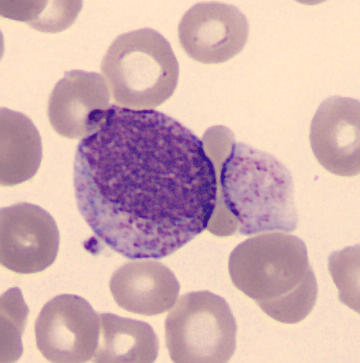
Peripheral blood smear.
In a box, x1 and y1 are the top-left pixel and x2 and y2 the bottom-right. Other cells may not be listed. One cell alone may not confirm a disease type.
x1=70 y1=106 x2=218 y2=259: myelocyte